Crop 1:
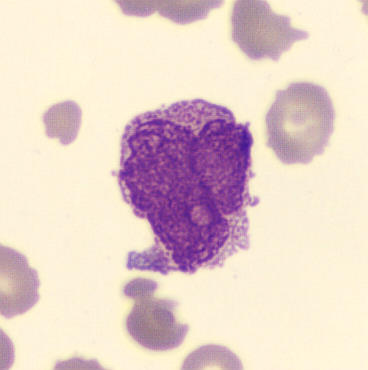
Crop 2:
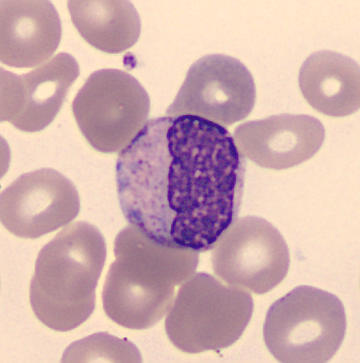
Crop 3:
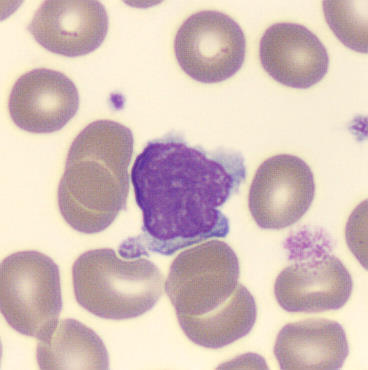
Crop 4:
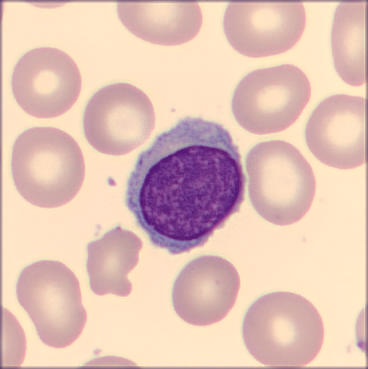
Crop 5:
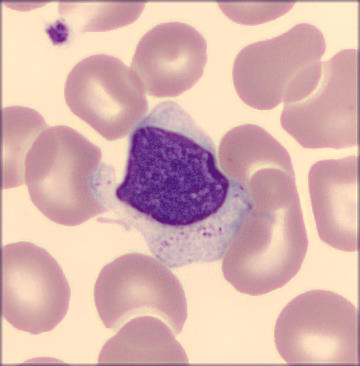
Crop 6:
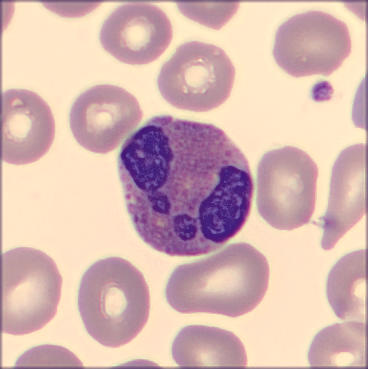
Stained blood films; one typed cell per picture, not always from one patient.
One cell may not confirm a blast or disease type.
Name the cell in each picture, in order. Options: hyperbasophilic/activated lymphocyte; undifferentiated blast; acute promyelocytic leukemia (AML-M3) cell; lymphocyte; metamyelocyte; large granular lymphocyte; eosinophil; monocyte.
Crop 1: acute promyelocytic leukemia (AML-M3) cell
Crop 2: metamyelocyte
Crop 3: large granular lymphocyte
Crop 4: lymphocyte
Crop 5: large granular lymphocyte
Crop 6: eosinophil